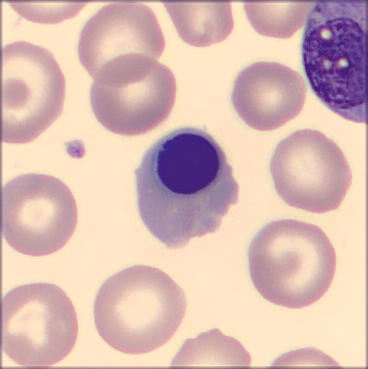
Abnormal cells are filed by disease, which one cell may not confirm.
Peripheral blood smear.
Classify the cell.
Erythroblast.